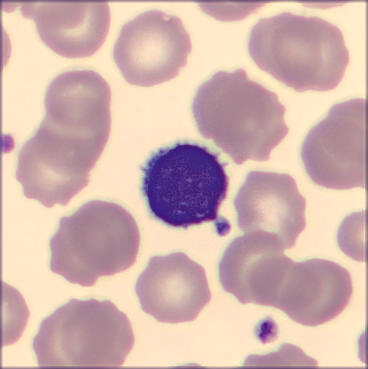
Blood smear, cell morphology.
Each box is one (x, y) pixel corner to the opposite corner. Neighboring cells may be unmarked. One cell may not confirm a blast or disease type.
Lymphocyte: (137, 137) to (228, 229)